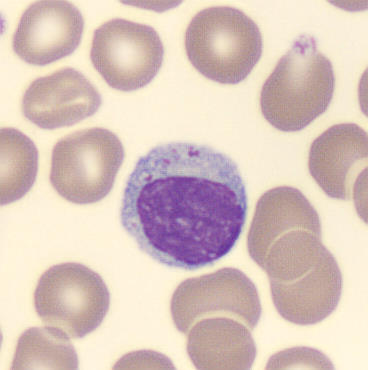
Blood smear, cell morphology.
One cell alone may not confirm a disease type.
The cell is a large granular lymphocyte.